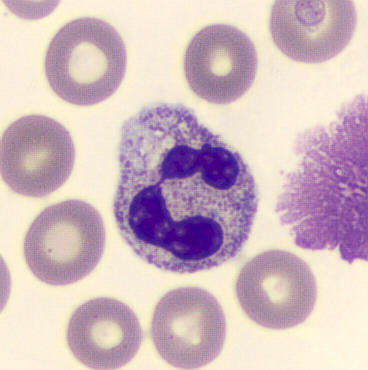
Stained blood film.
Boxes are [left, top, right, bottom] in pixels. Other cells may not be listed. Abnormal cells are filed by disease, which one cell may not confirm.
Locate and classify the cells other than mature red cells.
Neutrophil: [108, 102, 261, 276]